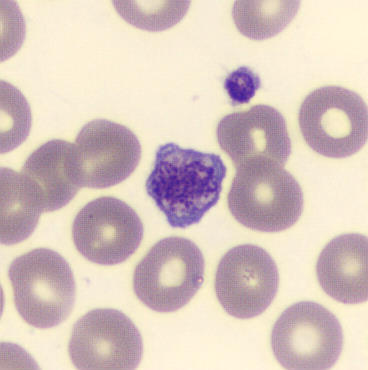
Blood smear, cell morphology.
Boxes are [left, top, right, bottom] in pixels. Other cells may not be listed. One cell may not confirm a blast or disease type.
[146, 140, 227, 230]: giant platelet